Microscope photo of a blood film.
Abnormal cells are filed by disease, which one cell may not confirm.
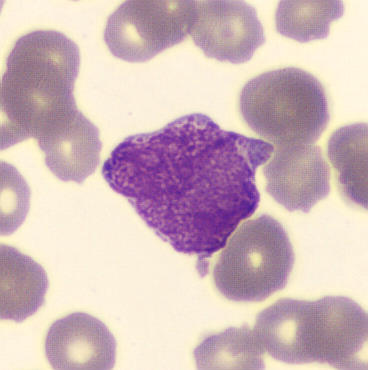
Acute promyelocytic leukemia (AML-M3) cell.